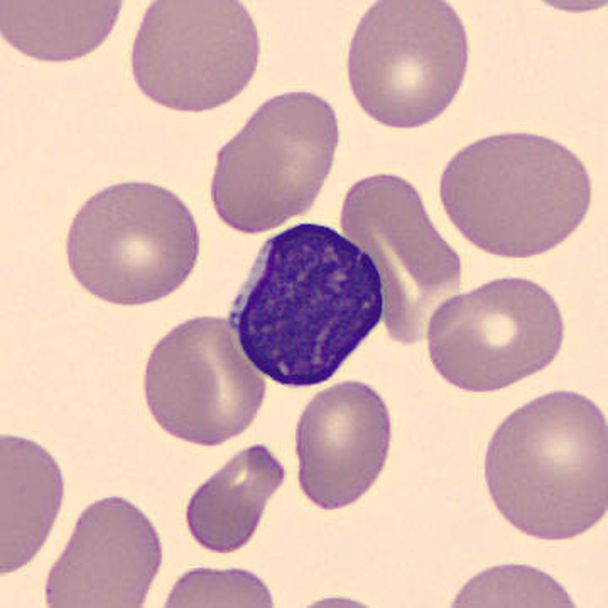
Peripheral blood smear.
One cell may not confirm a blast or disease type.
This is a chronic lymphocytic leukemia cell.